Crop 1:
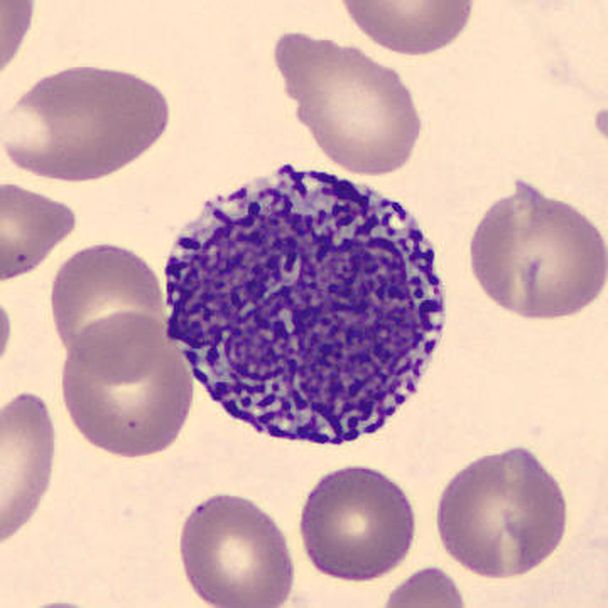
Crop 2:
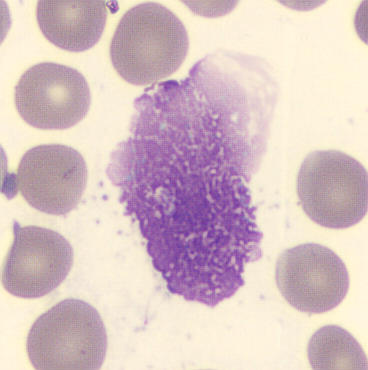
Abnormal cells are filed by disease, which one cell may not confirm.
Stained blood films; one typed cell per picture, not always from one patient.
Crop 1: basophil
Crop 2: lysed cell